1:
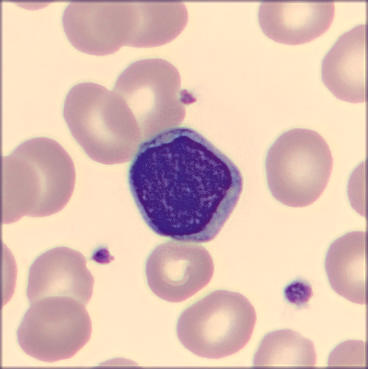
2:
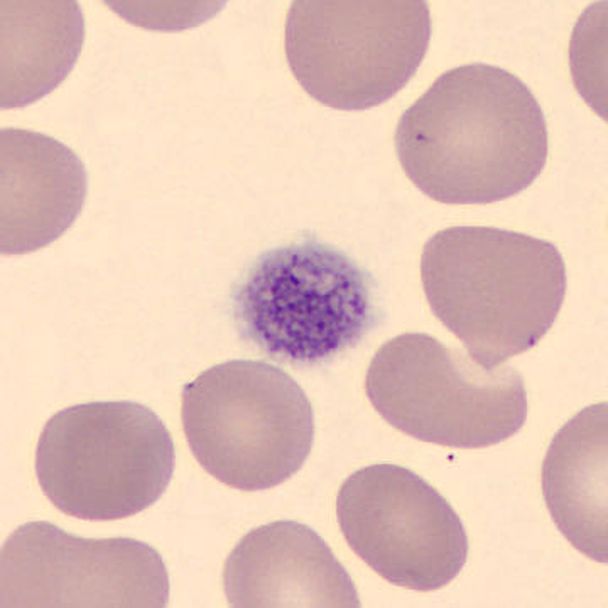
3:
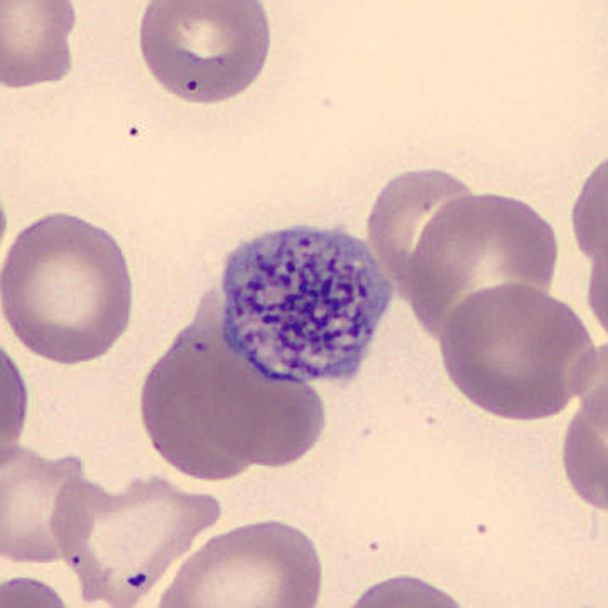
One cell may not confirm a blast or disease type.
Stained blood films; one typed cell per picture, not always from one patient.
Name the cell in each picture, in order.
1: chronic lymphocytic leukemia cell
2: giant platelet
3: giant platelet